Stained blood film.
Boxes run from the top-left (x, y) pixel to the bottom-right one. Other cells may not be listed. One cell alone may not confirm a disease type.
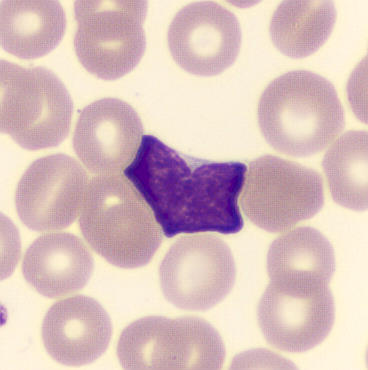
(125, 134) to (247, 238): follicular lymphoma cell